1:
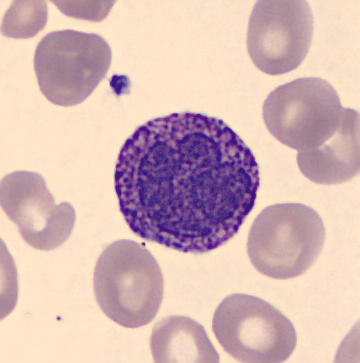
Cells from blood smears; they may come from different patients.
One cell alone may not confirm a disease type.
Acute promyelocytic leukemia (AML-M3) cell.
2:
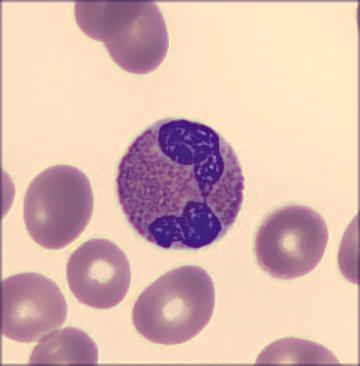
Eosinophil.